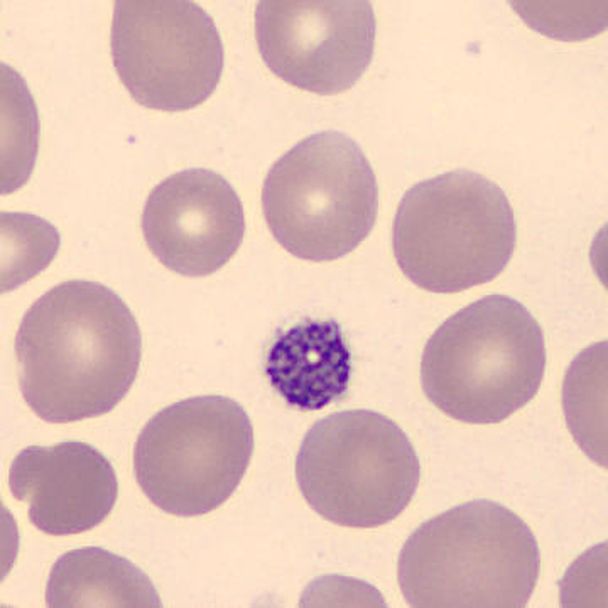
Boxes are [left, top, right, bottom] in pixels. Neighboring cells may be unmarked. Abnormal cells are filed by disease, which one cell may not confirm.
Microscope photo of a blood film.
Giant platelet: [260, 317, 368, 433]